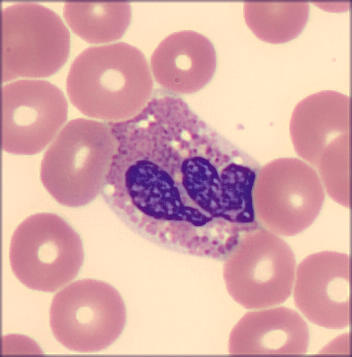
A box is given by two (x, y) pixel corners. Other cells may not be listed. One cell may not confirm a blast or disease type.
Blood smear, cell morphology.
Eosinophil: (99, 96)-(261, 262)